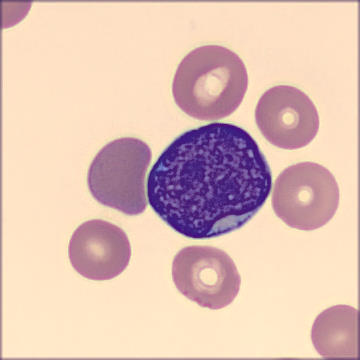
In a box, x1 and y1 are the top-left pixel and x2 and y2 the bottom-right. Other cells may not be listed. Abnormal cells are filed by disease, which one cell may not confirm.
Microscope photo of a blood film.
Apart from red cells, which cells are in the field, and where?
Lymphoblast: x1=145 y1=119 x2=273 y2=241